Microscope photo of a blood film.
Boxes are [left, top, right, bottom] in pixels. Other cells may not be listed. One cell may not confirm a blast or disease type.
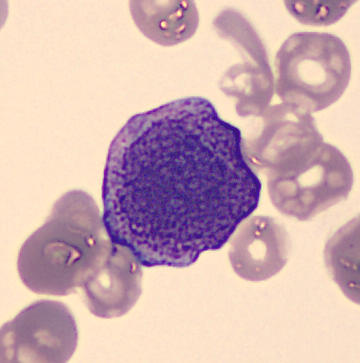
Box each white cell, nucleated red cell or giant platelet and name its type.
Acute promyelocytic leukemia (AML-M3) cell: [98, 97, 260, 269]